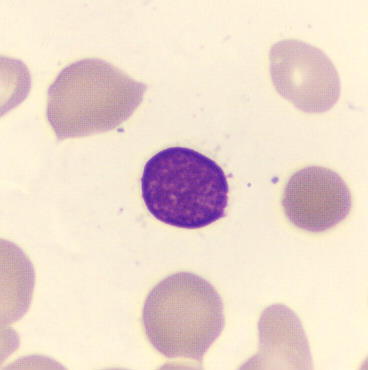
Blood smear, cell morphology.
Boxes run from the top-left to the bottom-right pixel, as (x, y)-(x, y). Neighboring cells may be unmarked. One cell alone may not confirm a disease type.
(138, 141)-(231, 233): follicular lymphoma cell